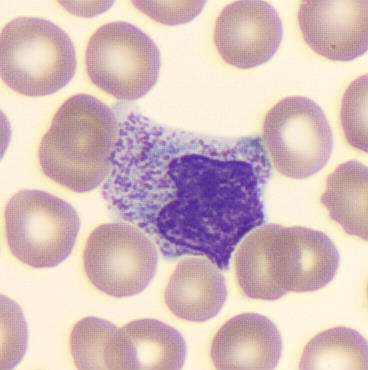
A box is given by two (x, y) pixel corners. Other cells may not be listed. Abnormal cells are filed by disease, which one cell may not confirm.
Microscope photo of a blood film.
Metamyelocyte: (96, 109)-(275, 270)